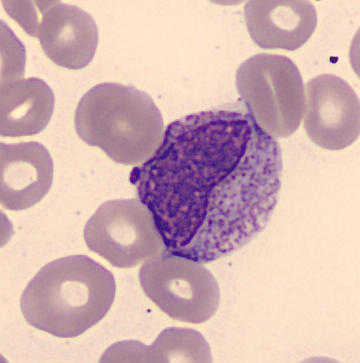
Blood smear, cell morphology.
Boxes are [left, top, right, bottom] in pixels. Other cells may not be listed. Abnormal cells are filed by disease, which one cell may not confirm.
[130, 102, 284, 264]: metamyelocyte